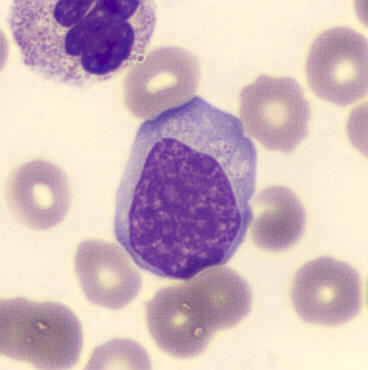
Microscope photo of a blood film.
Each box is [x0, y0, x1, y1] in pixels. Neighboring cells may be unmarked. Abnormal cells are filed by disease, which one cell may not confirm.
[0, 0, 161, 80]: neutrophil
[111, 97, 259, 279]: hyperbasophilic/activated lymphocyte